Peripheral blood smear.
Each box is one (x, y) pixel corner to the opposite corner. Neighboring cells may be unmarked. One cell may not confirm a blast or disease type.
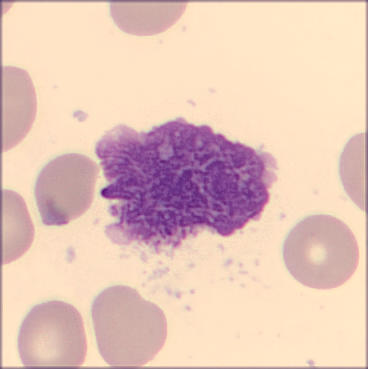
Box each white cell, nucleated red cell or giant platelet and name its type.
Lysed cell: (95, 117) to (277, 257)